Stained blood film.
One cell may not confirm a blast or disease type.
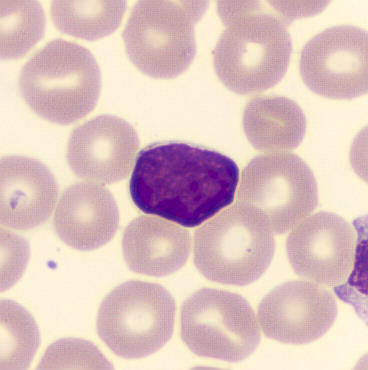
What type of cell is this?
This is a follicular lymphoma cell.